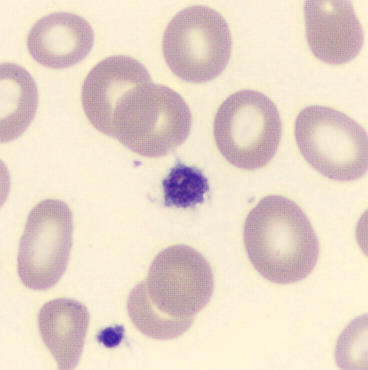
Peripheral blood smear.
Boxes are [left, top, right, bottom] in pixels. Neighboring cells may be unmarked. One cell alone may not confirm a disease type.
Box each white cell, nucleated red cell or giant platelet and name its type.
Giant platelet: [152, 157, 208, 215]